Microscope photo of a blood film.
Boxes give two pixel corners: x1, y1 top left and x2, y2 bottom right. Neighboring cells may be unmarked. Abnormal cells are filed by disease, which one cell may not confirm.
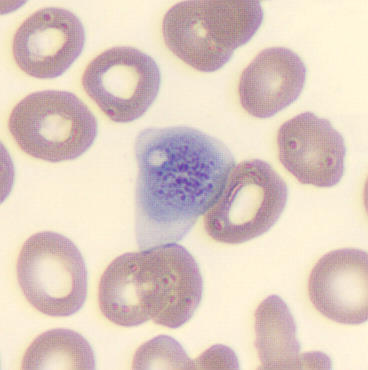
x1=131 y1=121 x2=234 y2=230: giant platelet